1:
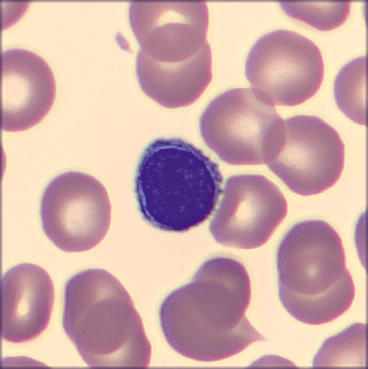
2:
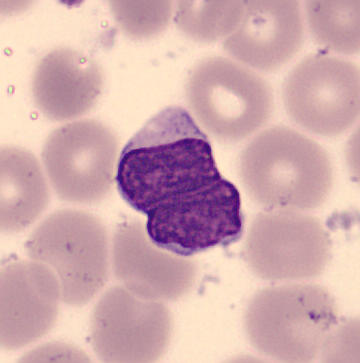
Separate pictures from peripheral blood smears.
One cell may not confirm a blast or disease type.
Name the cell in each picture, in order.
1: lymphocyte
2: Sézary cell